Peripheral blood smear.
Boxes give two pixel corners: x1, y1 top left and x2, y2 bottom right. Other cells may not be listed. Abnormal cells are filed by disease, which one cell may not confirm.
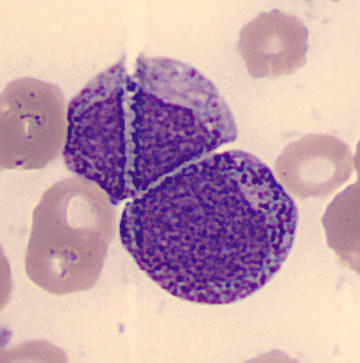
x1=118 y1=147 x2=300 y2=308: promyelocyte